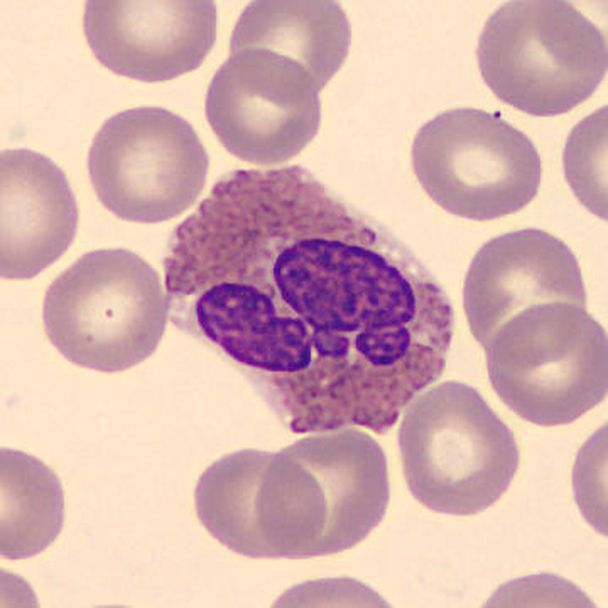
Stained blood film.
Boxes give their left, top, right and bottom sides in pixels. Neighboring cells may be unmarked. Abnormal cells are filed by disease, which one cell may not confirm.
Eosinophil: left=160, top=160, right=456, bottom=440